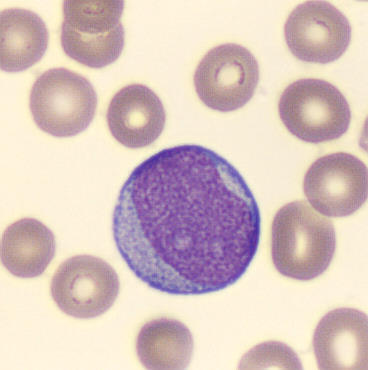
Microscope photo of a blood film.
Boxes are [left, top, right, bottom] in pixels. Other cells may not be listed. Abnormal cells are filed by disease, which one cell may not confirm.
Undifferentiated blast: [109, 141, 265, 296]